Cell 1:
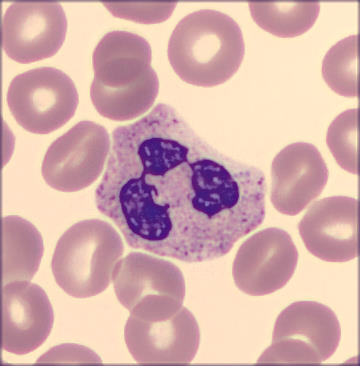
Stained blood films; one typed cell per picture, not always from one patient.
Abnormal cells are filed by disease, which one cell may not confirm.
Neutrophil.
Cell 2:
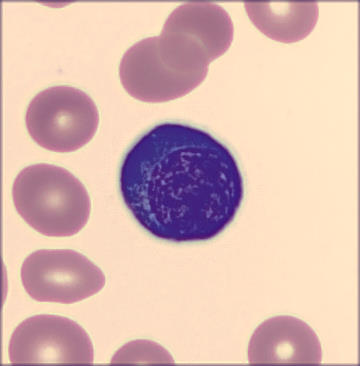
Erythroblast.
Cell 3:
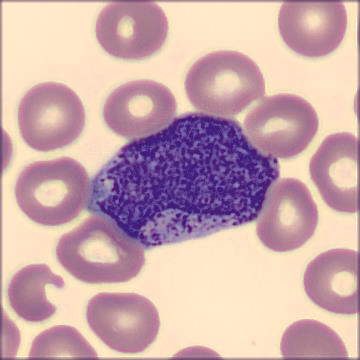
Acute promyelocytic leukemia (AML-M3) cell.
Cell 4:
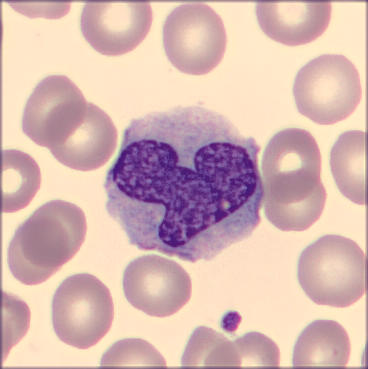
Monocyte.
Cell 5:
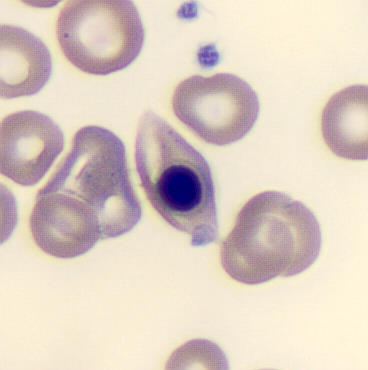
Erythroblast.
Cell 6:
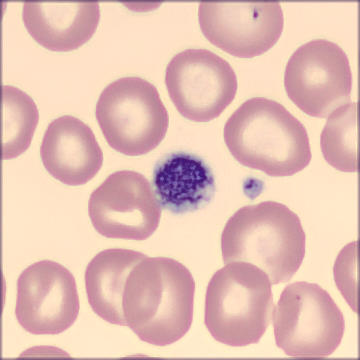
Giant platelet.
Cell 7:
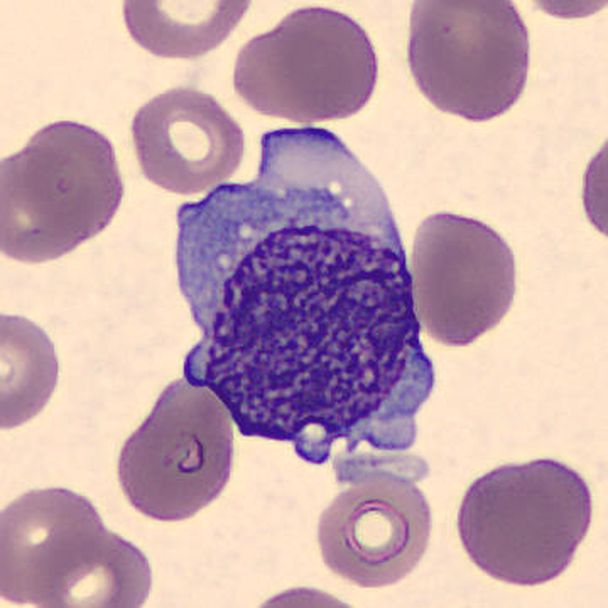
Hyperbasophilic/activated lymphocyte.
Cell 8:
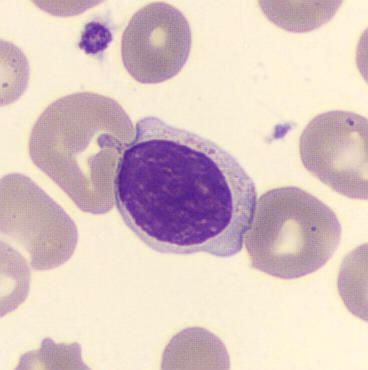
Lymphocyte.